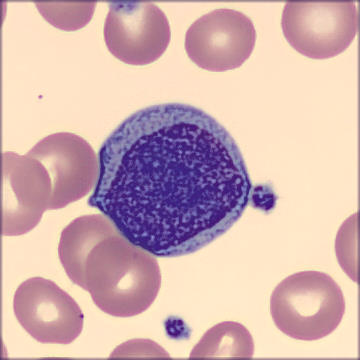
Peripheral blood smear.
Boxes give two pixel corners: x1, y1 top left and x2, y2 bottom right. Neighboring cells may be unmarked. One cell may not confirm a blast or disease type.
x1=89 y1=100 x2=251 y2=259: myeloblast